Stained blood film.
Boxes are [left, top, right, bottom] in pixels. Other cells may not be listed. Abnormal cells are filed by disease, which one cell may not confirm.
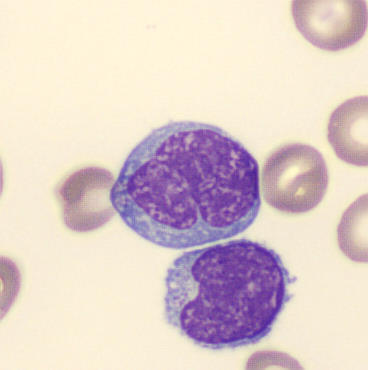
Hyperbasophilic/activated lymphocyte: [110, 116, 263, 251]
Lymphocyte: [168, 241, 282, 349]